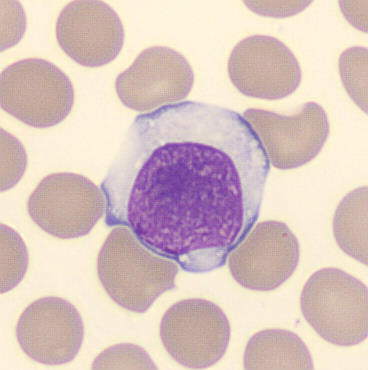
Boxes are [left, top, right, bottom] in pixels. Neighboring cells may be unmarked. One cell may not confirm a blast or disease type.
Blood smear, cell morphology.
Hyperbasophilic/activated lymphocyte: [114, 99, 271, 276]